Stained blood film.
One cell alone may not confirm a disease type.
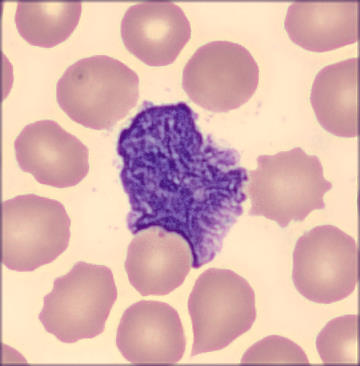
Lysed cell.